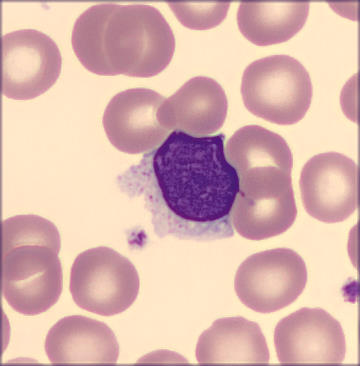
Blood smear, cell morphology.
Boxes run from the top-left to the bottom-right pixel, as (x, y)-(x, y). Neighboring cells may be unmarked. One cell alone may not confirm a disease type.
Large granular lymphocyte: (138, 129)-(238, 242)